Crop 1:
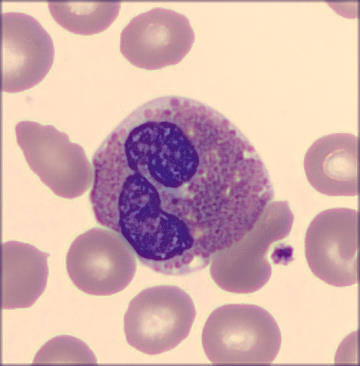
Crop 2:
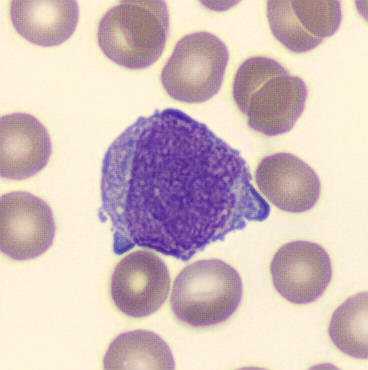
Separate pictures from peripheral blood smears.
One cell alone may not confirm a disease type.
Crop 1: eosinophil
Crop 2: acute promyelocytic leukemia (AML-M3) cell